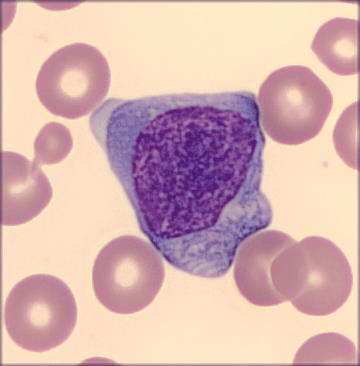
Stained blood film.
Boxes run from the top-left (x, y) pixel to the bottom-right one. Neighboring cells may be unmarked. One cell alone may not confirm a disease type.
Hyperbasophilic/activated lymphocyte: (104, 88) to (268, 280)